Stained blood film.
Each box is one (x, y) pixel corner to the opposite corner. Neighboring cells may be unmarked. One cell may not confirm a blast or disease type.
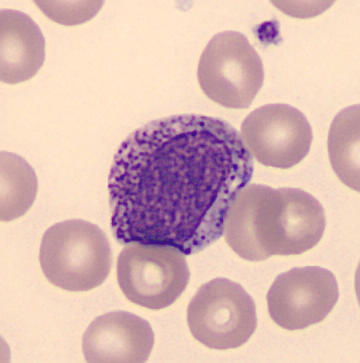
(104, 113) to (251, 257): myelocyte